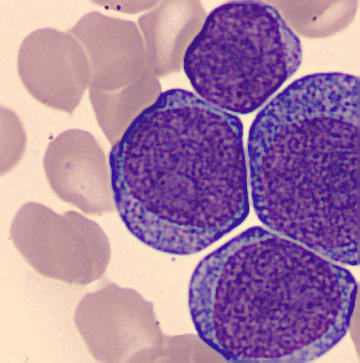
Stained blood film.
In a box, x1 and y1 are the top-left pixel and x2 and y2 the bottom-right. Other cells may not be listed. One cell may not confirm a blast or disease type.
x1=107 y1=87 x2=249 y2=257: monoblast
x1=183 y1=1 x2=300 y2=116: monoblast
x1=185 y1=226 x2=356 y2=363: monoblast
x1=244 y1=68 x2=360 y2=271: monoblast
4 cells are marked: monoblast (4).